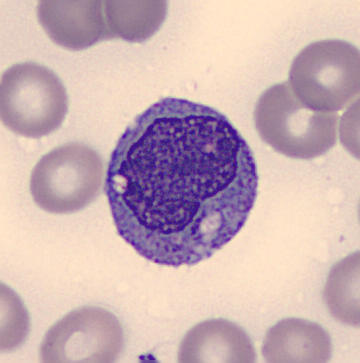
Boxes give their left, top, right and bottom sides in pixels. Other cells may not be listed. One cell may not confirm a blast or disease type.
Microscope photo of a blood film.
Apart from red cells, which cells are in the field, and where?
Monoblast: left=102, top=96, right=260, bottom=270